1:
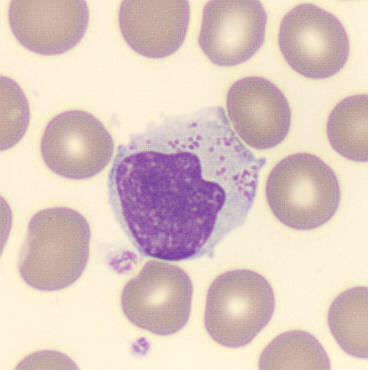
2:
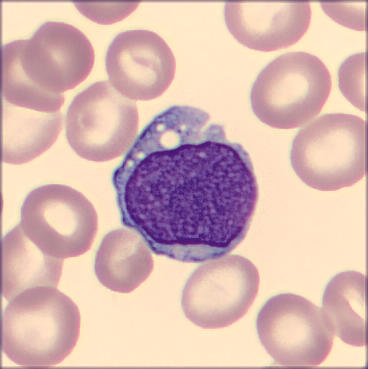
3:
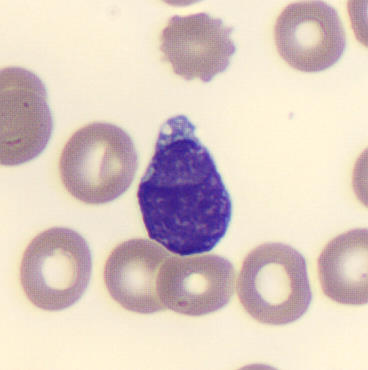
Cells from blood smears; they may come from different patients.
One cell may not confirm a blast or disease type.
1: large granular lymphocyte
2: lymphoblast
3: lymphoblast